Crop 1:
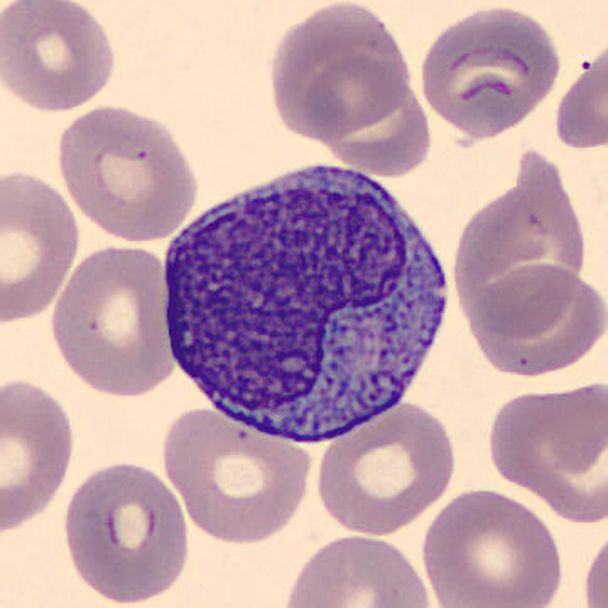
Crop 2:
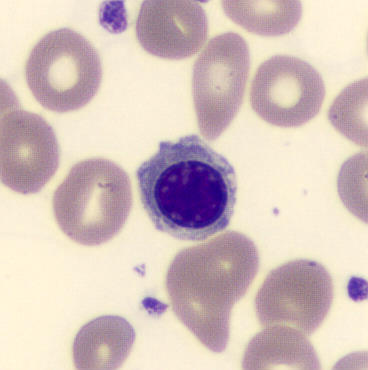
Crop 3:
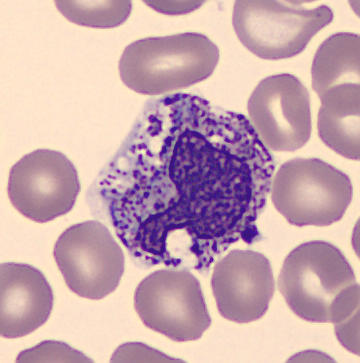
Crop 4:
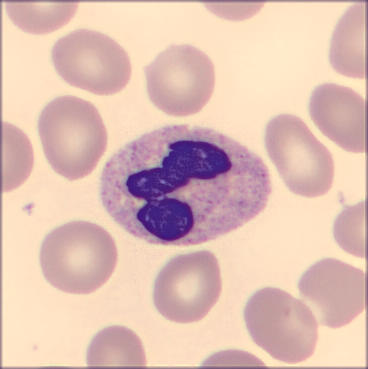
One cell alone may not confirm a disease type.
Separate pictures from peripheral blood smears.
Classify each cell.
Crop 1: promyelocyte
Crop 2: erythroblast
Crop 3: myelocyte
Crop 4: neutrophil